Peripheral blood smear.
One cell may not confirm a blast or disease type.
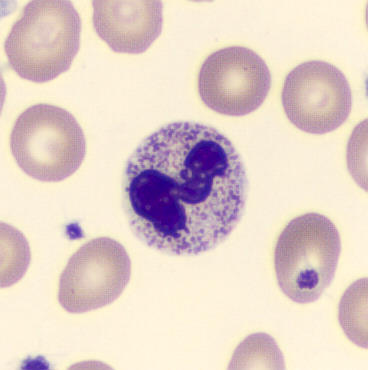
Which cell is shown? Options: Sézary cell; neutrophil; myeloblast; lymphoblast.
This is a neutrophil.